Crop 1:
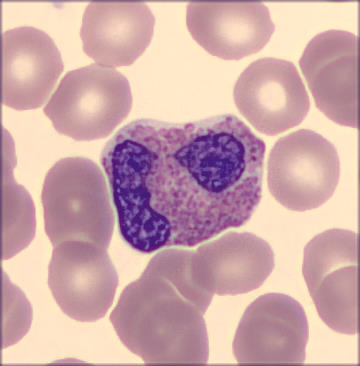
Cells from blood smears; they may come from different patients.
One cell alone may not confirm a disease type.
Eosinophil.
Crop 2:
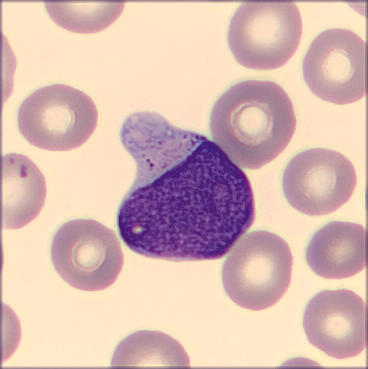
Myeloblast.
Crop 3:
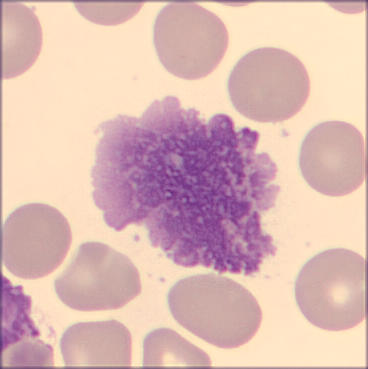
Lysed cell.
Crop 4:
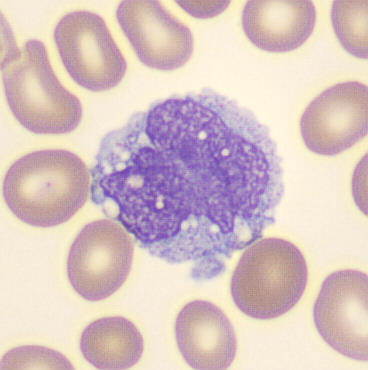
Monocyte.
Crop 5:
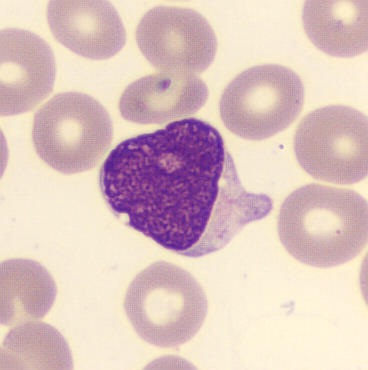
Myeloblast.
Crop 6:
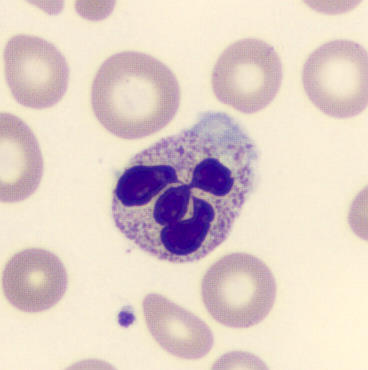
Neutrophil.